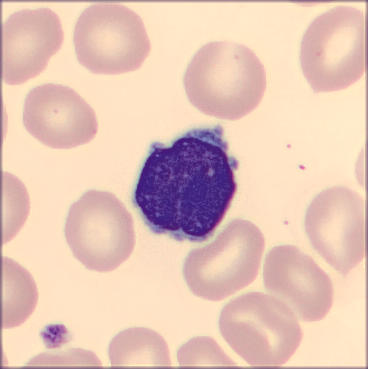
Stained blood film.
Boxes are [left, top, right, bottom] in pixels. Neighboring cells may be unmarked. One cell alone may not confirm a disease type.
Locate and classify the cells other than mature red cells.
Sézary cell: [132, 124, 238, 243]